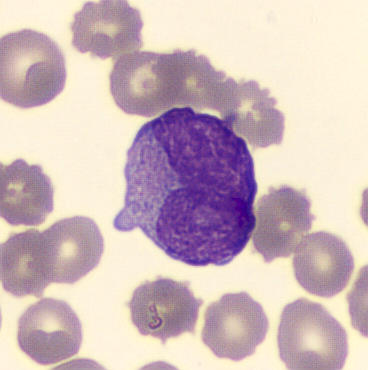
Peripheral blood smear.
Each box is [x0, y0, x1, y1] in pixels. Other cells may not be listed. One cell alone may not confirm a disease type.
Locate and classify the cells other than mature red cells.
Acute promyelocytic leukemia (AML-M3) cell: [115, 107, 259, 269]